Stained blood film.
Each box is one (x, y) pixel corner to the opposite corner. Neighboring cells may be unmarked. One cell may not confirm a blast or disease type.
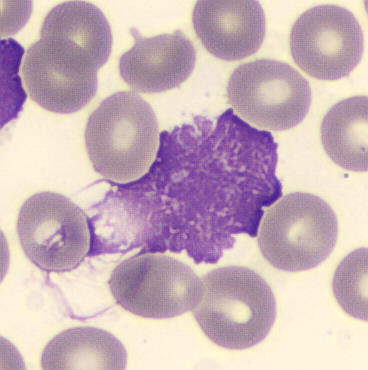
(94, 109) to (280, 266): lysed cell